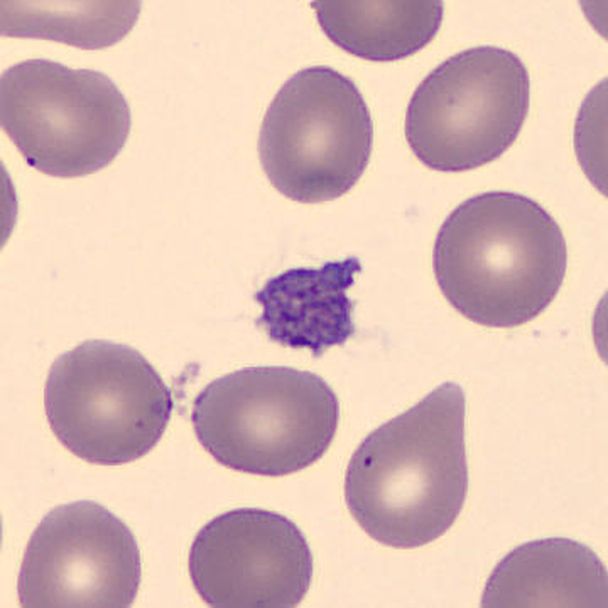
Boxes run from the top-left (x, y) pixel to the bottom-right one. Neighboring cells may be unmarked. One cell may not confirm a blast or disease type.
Peripheral blood smear.
Giant platelet: (254, 260) to (362, 355)